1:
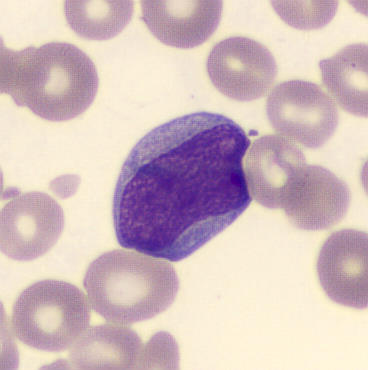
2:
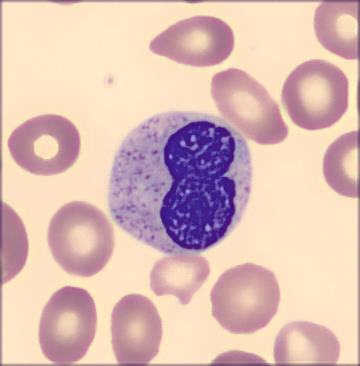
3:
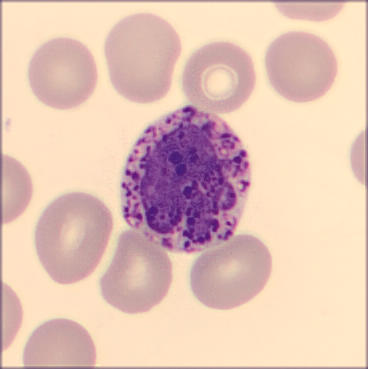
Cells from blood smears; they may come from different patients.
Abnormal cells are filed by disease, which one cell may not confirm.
1: myeloblast
2: metamyelocyte
3: basophil